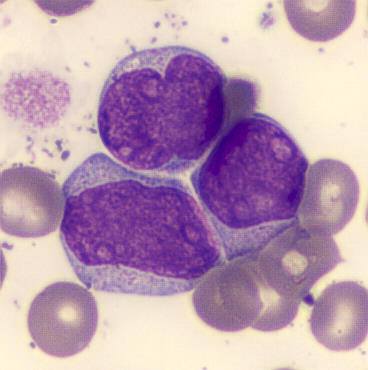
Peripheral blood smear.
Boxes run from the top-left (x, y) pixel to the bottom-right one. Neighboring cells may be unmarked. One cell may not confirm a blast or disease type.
3 cells are marked: monoblast (3).
Monoblast: (54, 155) to (223, 298)
Monoblast: (96, 43) to (225, 177)
Monoblast: (194, 115) to (309, 249)